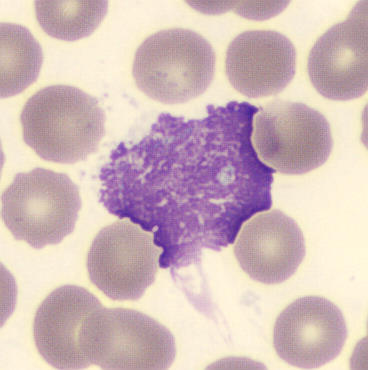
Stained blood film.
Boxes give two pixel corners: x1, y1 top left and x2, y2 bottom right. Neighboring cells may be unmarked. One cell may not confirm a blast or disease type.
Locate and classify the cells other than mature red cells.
Lysed cell: x1=97 y1=98 x2=277 y2=269